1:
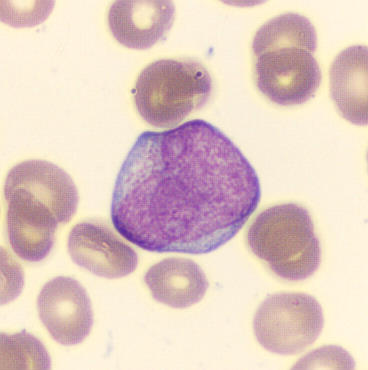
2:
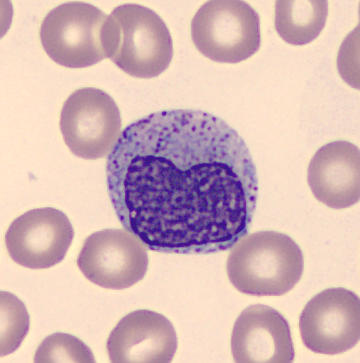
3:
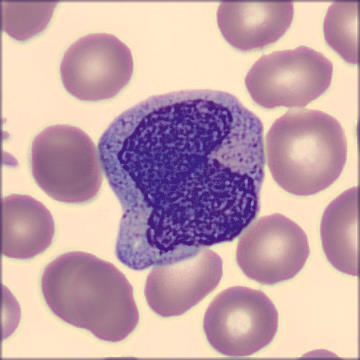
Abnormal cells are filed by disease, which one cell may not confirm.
Stained blood films; one typed cell per picture, not always from one patient.
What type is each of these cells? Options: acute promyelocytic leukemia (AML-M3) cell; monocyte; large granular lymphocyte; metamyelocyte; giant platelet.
1: acute promyelocytic leukemia (AML-M3) cell
2: metamyelocyte
3: acute promyelocytic leukemia (AML-M3) cell